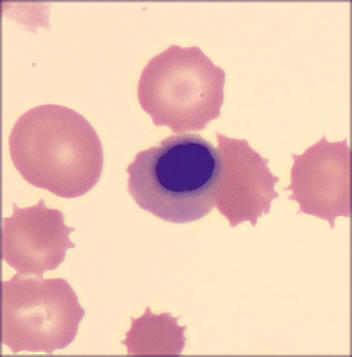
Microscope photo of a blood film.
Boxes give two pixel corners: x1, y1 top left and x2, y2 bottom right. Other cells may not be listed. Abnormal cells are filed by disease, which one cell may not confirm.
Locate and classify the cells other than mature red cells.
Erythroblast: x1=127 y1=134 x2=221 y2=221